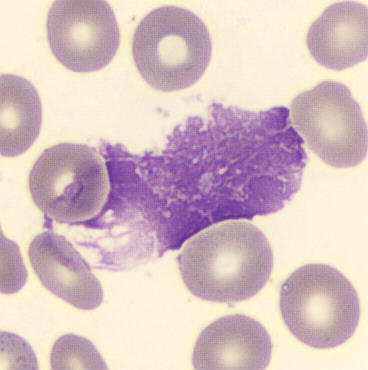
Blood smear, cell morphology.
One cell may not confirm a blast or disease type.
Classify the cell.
This is a lysed cell.